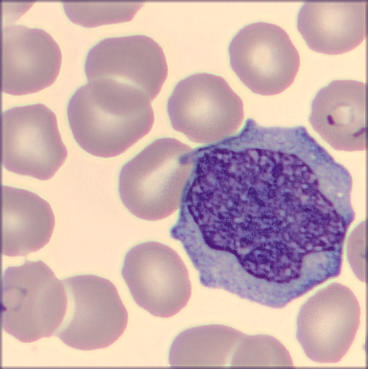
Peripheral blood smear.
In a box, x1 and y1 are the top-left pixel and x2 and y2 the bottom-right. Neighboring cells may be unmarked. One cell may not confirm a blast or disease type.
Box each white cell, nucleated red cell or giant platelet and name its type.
Monocyte: x1=169 y1=120 x2=354 y2=310